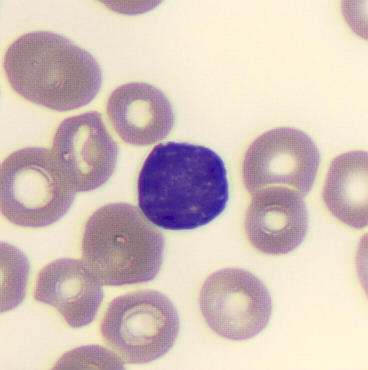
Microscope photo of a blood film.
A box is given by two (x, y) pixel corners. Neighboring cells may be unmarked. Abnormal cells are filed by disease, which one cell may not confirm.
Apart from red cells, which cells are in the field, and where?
Lymphoblast: (134, 137)-(232, 232)